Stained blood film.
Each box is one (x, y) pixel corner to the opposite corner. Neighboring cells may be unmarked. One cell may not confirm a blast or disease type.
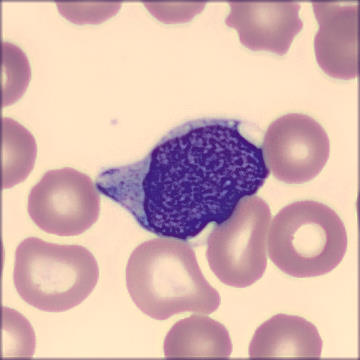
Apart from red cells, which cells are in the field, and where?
Lymphoblast: (98, 114) to (268, 241)